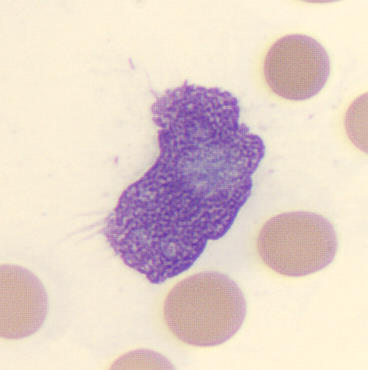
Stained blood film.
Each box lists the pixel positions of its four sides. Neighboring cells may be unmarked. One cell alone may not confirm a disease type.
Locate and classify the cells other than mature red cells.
Lysed cell: left=103, top=81, right=267, bottom=287